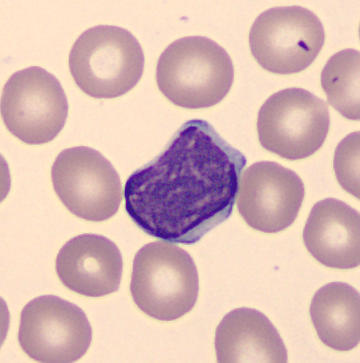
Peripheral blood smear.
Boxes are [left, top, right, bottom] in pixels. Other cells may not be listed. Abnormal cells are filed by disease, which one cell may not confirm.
[122, 117, 246, 247]: chronic lymphocytic leukemia cell